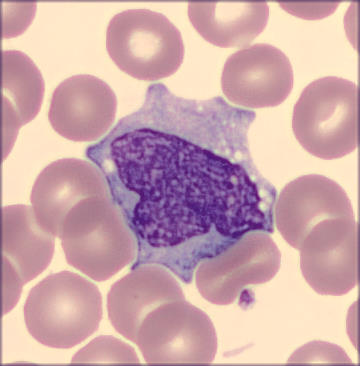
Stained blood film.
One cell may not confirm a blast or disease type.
Classified as a monocyte.